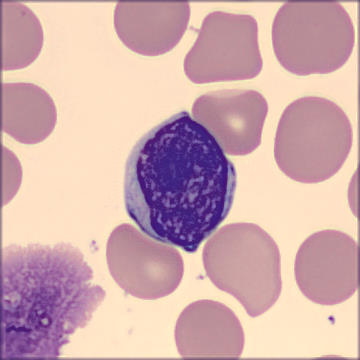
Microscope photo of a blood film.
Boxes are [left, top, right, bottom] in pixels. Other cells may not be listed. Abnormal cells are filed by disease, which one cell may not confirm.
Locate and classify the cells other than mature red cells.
Lysed cell: [0, 225, 124, 360]
Chronic lymphocytic leukemia cell: [123, 112, 238, 252]